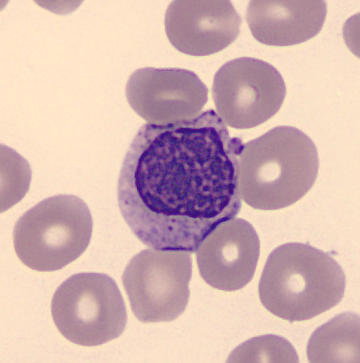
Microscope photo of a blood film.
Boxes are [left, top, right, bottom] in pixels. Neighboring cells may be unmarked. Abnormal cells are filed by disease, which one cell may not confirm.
[116, 104, 240, 253]: myelocyte